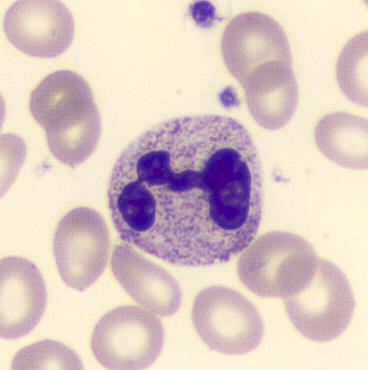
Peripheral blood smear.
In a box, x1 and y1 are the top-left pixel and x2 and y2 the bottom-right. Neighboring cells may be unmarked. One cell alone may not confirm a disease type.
Neutrophil: x1=105 y1=114 x2=266 y2=269